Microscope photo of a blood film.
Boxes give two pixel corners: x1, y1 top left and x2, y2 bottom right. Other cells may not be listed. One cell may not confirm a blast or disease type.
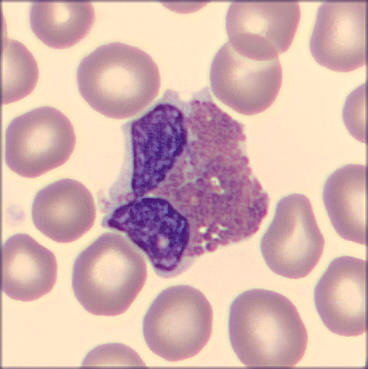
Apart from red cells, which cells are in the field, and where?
Eosinophil: x1=99 y1=84 x2=267 y2=278